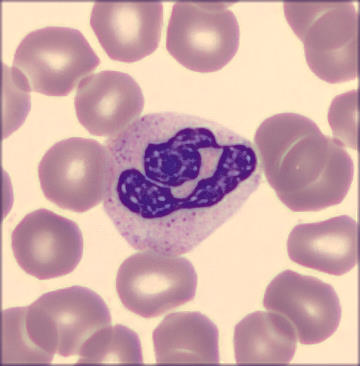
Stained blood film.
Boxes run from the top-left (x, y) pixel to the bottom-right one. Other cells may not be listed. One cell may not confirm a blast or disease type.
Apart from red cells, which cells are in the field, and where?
Neutrophil: (102, 107) to (261, 256)